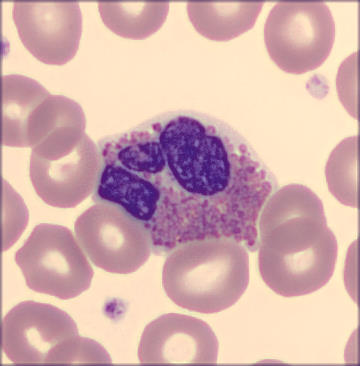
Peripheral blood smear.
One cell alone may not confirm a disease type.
The cell is an eosinophil.